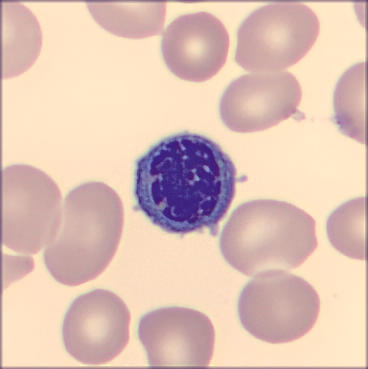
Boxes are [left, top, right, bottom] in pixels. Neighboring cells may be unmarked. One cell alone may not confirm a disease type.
Peripheral blood smear.
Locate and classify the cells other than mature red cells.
Erythroblast: [132, 128, 237, 237]